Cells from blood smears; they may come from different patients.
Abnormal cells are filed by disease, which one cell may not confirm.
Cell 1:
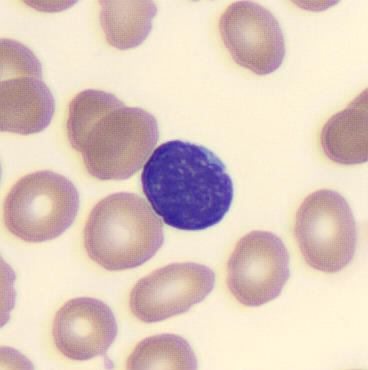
Lymphoblast.
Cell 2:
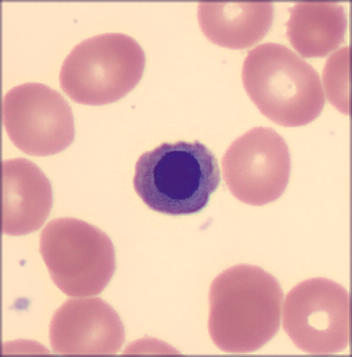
Erythroblast.
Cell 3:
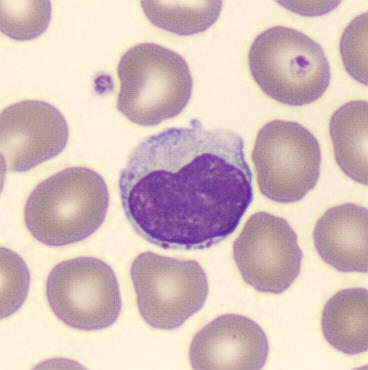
Large granular lymphocyte.
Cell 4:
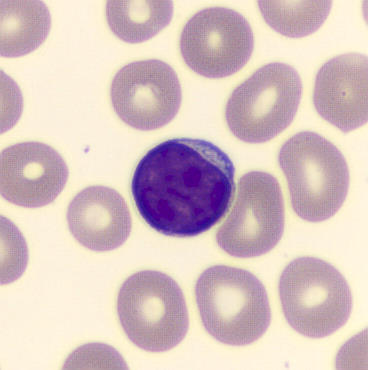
Chronic lymphocytic leukemia cell.